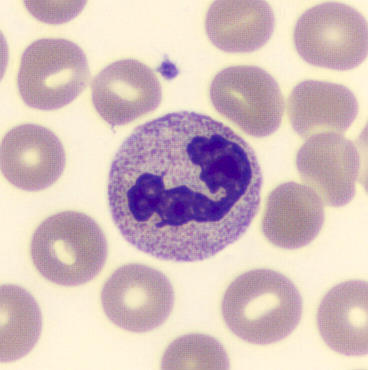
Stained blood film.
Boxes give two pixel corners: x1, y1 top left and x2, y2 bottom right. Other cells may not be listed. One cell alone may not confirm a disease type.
x1=104 y1=108 x2=265 y2=265: neutrophil